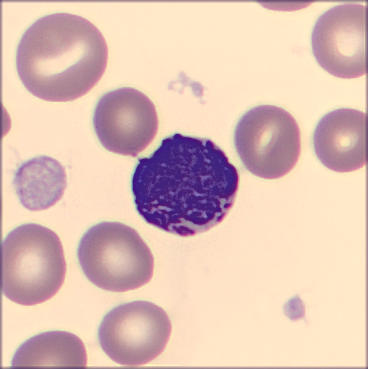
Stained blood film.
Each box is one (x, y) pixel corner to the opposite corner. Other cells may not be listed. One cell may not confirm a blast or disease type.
Basophil: (129, 131) to (239, 238)